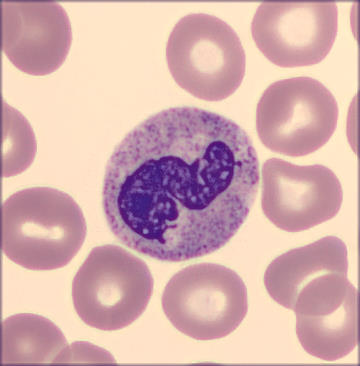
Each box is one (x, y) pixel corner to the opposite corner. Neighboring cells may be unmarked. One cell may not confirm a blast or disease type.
Stained blood film.
Neutrophil: (101, 105) to (259, 264)